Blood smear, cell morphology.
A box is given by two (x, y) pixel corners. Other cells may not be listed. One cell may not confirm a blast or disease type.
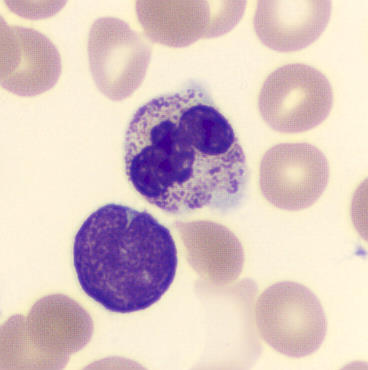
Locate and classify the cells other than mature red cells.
Lymphocyte: (71, 201)-(178, 314)
Neutrophil: (121, 82)-(249, 216)